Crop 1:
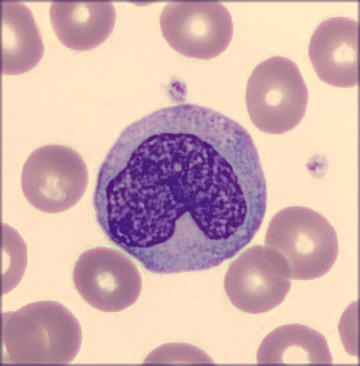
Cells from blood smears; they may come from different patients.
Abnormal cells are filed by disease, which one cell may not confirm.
Monocyte.
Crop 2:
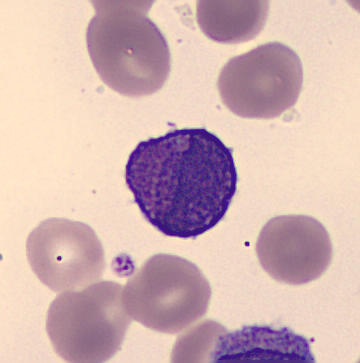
Acute promyelocytic leukemia (AML-M3) cell.
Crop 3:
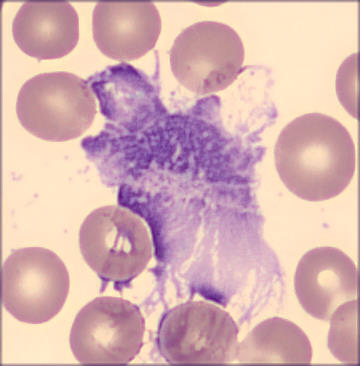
Lysed cell.